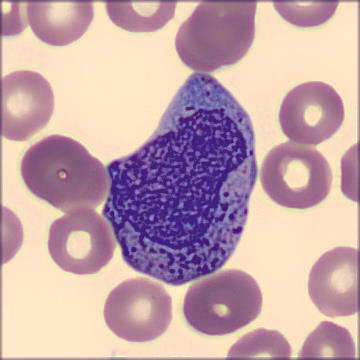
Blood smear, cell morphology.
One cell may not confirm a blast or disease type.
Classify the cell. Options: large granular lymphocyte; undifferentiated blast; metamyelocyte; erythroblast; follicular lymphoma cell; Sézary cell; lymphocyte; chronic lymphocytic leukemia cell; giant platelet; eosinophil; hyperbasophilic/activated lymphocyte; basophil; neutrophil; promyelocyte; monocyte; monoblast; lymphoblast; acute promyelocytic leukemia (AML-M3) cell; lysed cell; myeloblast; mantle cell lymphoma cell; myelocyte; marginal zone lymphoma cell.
This is an acute promyelocytic leukemia (AML-M3) cell.